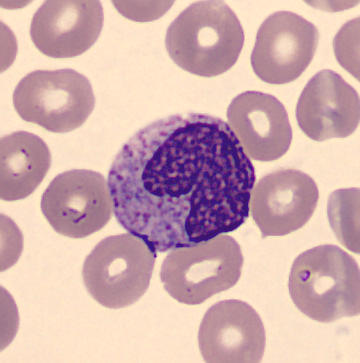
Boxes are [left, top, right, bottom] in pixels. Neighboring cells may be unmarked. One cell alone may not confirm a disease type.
Stained blood film.
Metamyelocyte: [106, 110, 257, 254]